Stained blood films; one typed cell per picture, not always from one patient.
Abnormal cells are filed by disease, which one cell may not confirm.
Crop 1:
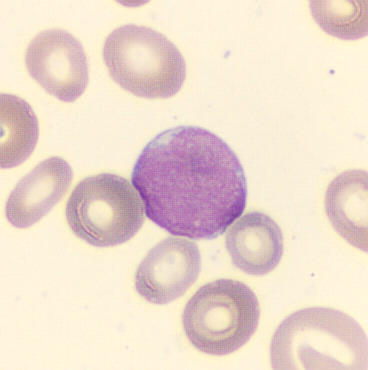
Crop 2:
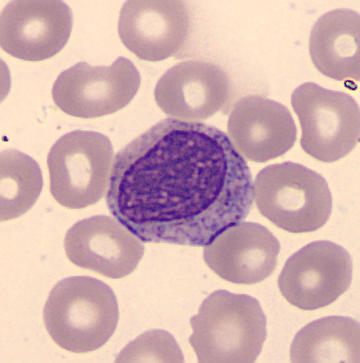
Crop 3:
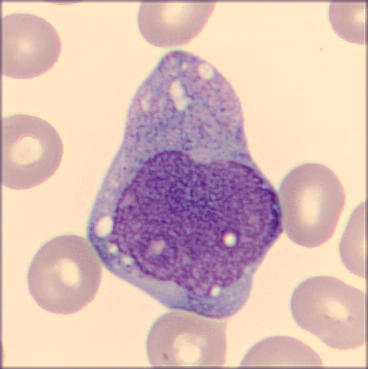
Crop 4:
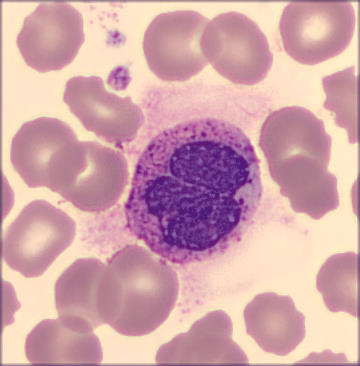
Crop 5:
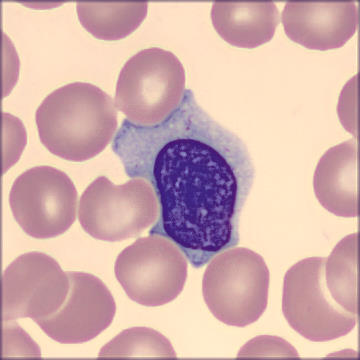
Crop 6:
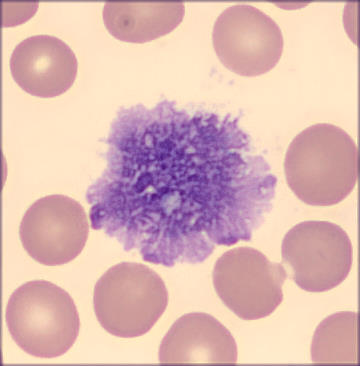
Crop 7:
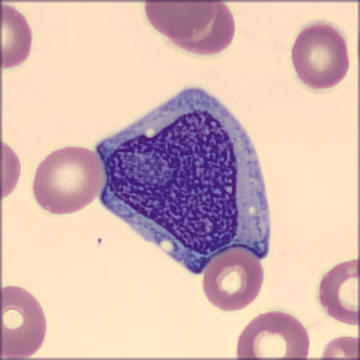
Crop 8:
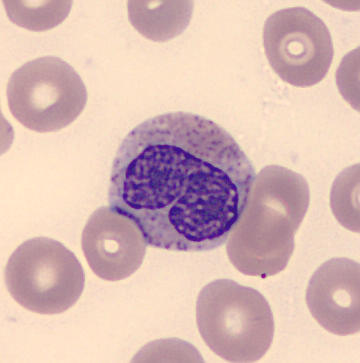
Crop 1: lymphoblast
Crop 2: myelocyte
Crop 3: monoblast
Crop 4: basophil
Crop 5: large granular lymphocyte
Crop 6: lysed cell
Crop 7: undifferentiated blast
Crop 8: metamyelocyte